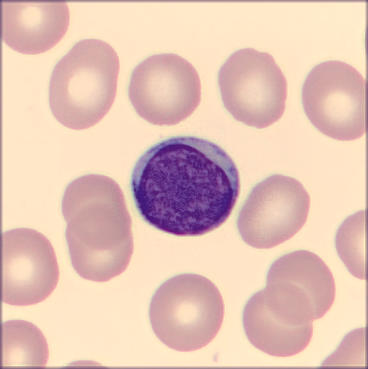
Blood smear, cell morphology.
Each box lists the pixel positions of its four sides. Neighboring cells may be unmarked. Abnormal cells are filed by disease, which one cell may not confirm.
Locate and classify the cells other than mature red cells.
Lymphocyte: left=129, top=134, right=241, bottom=238